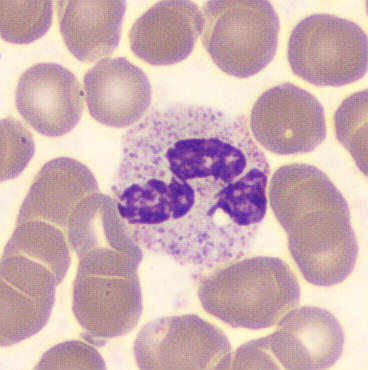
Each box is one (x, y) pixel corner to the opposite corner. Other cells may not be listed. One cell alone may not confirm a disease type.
Blood smear, cell morphology.
Neutrophil: (110, 100) to (274, 275)